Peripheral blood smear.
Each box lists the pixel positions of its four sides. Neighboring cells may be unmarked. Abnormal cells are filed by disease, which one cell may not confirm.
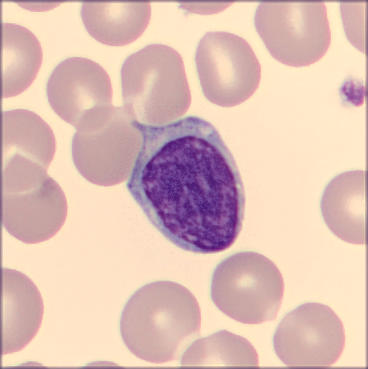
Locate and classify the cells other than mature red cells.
Chronic lymphocytic leukemia cell: left=127, top=116, right=246, bottom=255